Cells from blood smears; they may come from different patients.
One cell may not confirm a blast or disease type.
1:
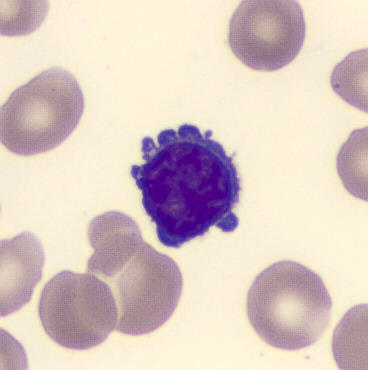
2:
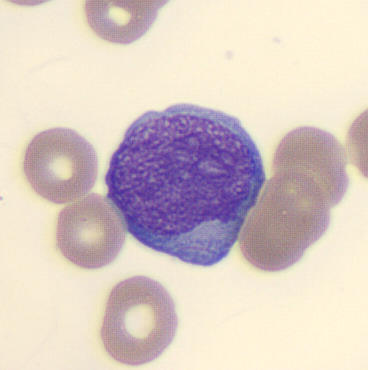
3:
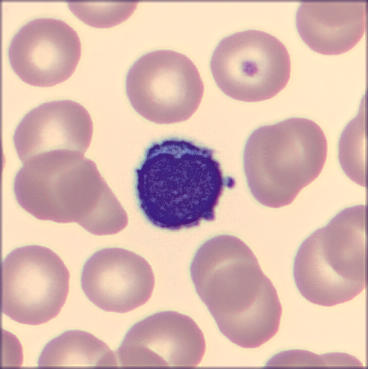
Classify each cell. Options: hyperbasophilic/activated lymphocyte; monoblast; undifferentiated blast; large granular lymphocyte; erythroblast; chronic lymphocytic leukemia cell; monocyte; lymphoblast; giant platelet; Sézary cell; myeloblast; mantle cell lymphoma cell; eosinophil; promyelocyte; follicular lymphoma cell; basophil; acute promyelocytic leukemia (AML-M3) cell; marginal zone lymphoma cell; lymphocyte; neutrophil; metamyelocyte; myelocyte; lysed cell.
1: lymphocyte
2: myeloblast
3: lymphocyte